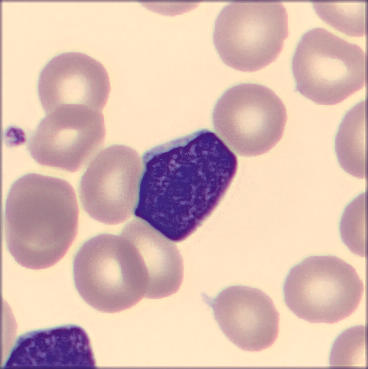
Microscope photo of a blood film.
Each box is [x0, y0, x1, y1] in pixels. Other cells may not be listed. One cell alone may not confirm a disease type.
[133, 127, 237, 241]: chronic lymphocytic leukemia cell